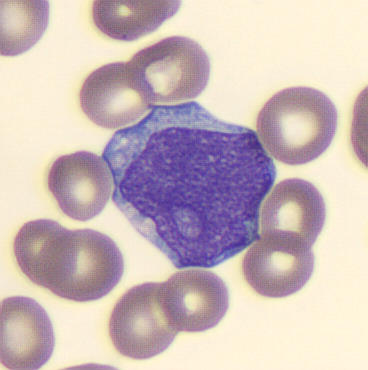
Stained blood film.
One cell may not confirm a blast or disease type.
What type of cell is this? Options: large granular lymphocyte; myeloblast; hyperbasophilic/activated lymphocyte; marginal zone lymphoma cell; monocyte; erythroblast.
The cell is a myeloblast.